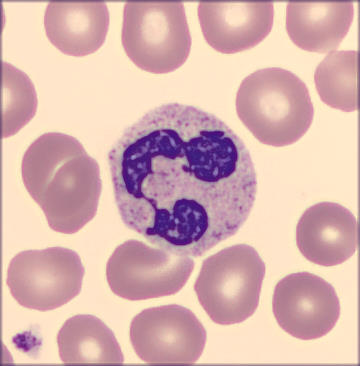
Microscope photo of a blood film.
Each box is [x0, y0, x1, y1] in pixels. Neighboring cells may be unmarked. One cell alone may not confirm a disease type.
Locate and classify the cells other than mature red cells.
Neutrophil: [107, 100, 257, 258]